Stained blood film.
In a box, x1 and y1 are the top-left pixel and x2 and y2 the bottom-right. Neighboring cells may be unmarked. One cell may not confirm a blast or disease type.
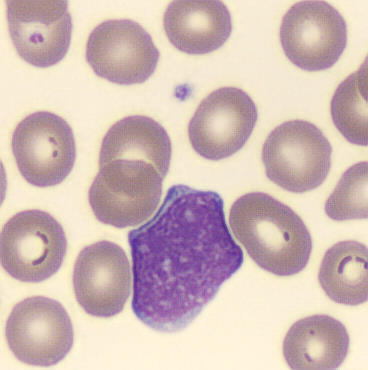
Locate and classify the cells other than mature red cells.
Undifferentiated blast: x1=124 y1=179 x2=244 y2=334